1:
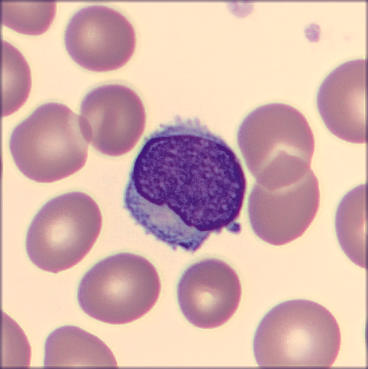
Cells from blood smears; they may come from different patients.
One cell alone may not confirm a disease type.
Lymphocyte.
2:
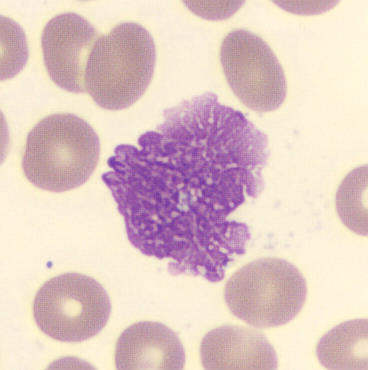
Lysed cell.